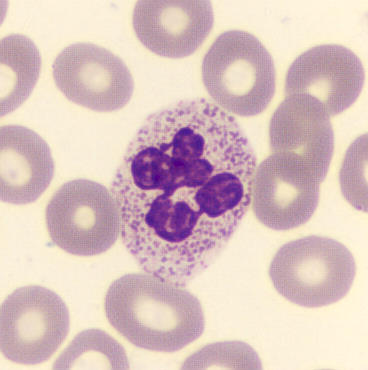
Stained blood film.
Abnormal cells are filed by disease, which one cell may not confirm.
This is a neutrophil.